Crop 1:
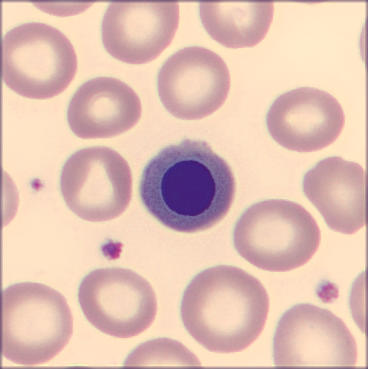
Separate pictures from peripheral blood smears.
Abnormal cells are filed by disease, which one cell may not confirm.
Erythroblast.
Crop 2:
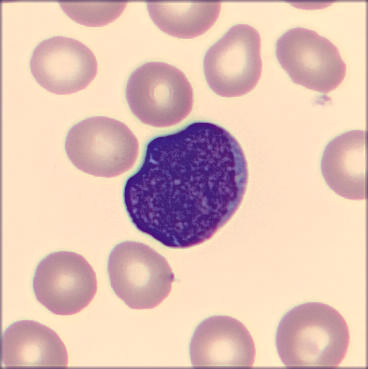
Lymphoblast.
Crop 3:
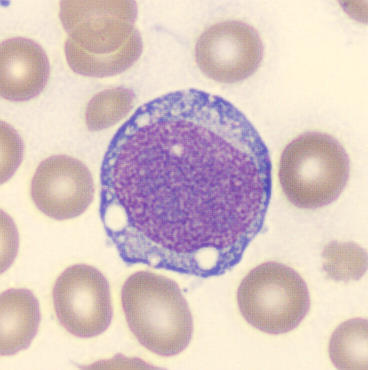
Monoblast.